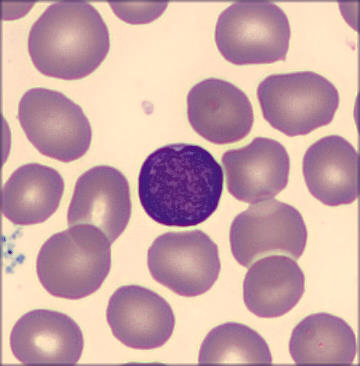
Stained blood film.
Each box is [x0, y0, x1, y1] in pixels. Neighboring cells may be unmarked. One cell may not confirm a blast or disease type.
[136, 141, 222, 229]: follicular lymphoma cell